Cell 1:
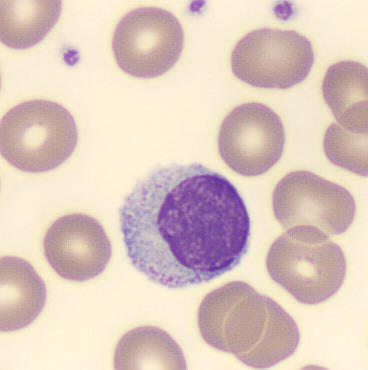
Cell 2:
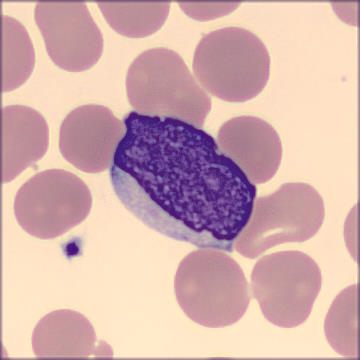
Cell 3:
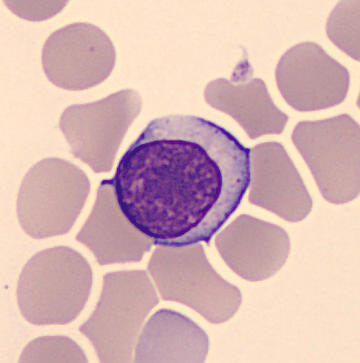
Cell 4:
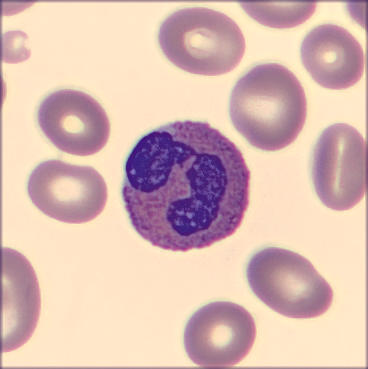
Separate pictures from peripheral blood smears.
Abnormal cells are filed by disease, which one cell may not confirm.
Cell 1: large granular lymphocyte
Cell 2: undifferentiated blast
Cell 3: large granular lymphocyte
Cell 4: eosinophil